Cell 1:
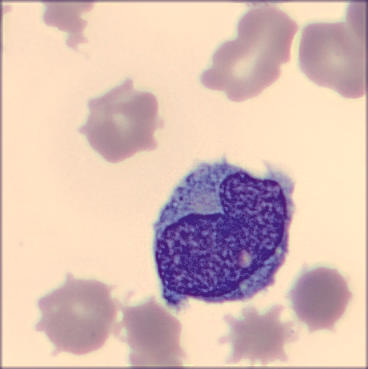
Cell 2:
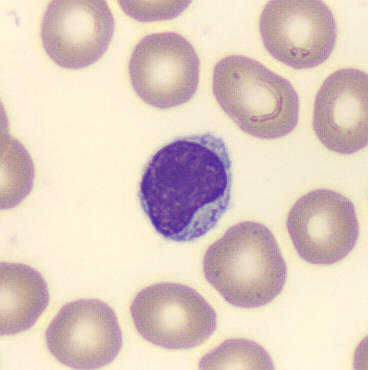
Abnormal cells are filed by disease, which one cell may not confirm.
Stained blood films; one typed cell per picture, not always from one patient.
Cell 1: monocyte
Cell 2: large granular lymphocyte